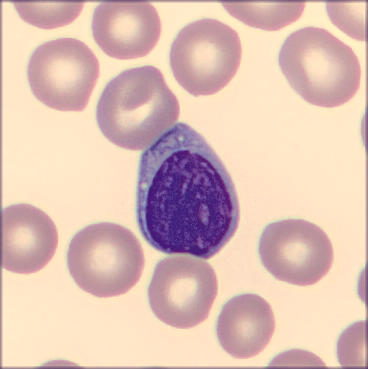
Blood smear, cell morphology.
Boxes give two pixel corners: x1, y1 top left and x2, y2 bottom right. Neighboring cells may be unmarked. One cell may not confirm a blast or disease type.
Lymphocyte: x1=132 y1=121 x2=241 y2=259